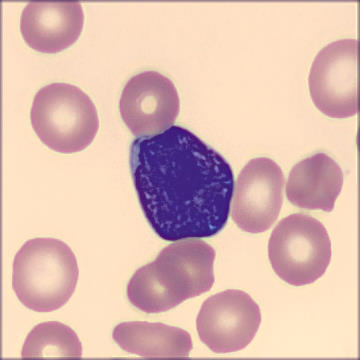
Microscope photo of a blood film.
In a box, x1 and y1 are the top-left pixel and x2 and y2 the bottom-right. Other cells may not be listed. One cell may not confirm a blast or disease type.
x1=128 y1=122 x2=235 y2=242: undifferentiated blast